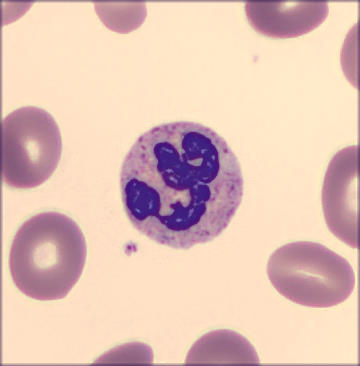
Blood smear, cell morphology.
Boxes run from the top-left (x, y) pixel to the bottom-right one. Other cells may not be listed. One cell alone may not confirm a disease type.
Neutrophil: (118, 118) to (244, 250)